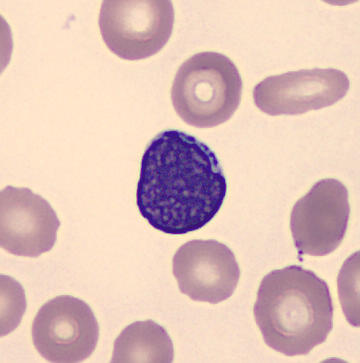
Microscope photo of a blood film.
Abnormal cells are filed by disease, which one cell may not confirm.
Cell type: lymphoblast.